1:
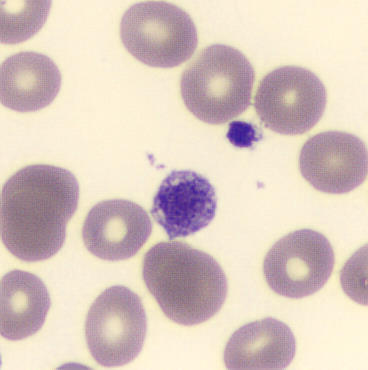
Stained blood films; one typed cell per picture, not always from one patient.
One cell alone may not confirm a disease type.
Giant platelet.
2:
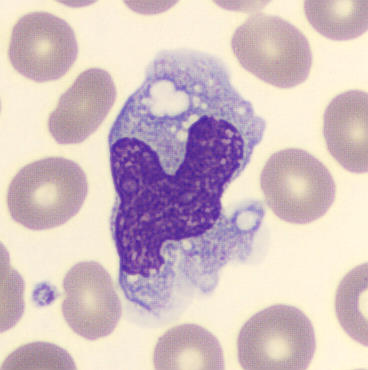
Monocyte.
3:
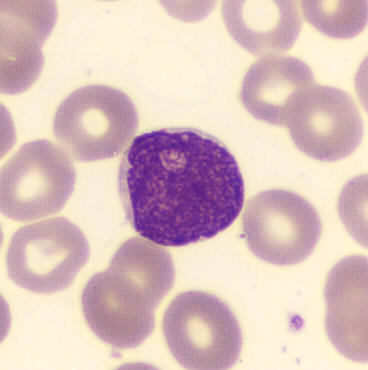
Myeloblast.